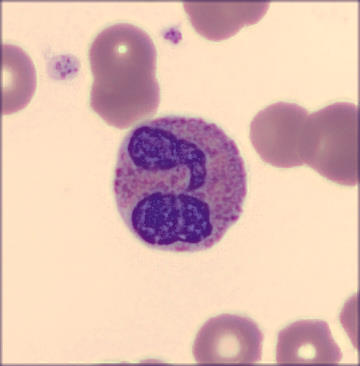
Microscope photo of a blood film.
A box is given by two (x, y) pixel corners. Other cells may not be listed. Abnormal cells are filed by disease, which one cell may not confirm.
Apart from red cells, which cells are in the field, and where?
Eosinophil: (109, 114)-(247, 256)